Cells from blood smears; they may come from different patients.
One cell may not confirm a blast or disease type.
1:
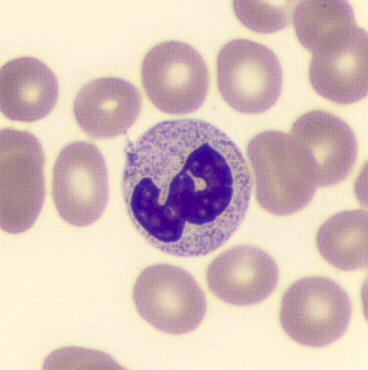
Neutrophil.
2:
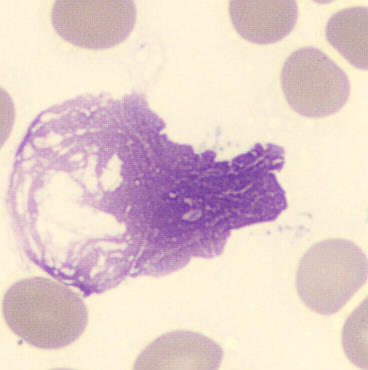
Lysed cell.
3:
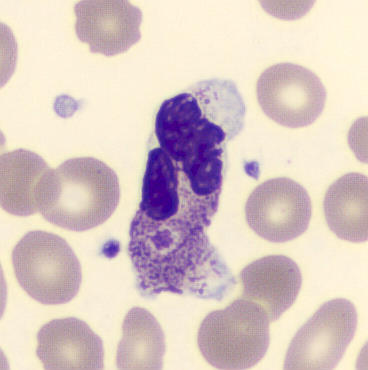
Neutrophil.
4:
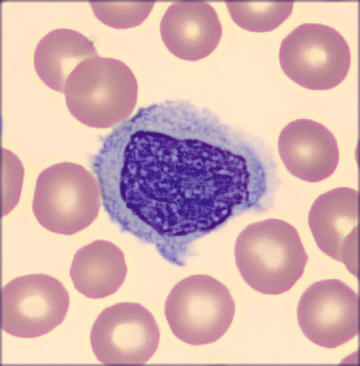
Marginal zone lymphoma cell.